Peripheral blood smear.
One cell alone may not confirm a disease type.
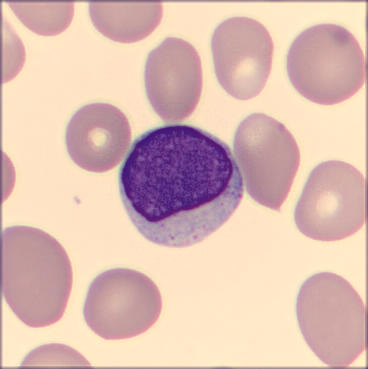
Lymphocyte.